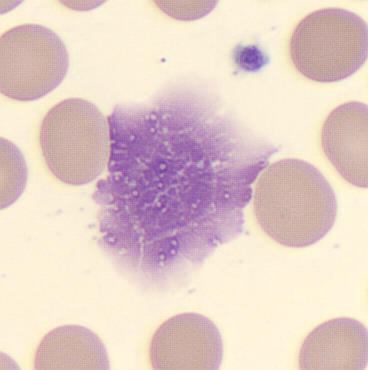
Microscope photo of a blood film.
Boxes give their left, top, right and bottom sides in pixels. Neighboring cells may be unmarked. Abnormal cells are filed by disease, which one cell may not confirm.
left=91, top=83, right=270, bottom=296: lysed cell